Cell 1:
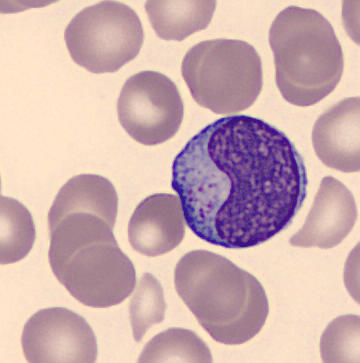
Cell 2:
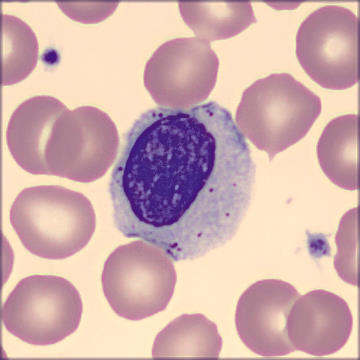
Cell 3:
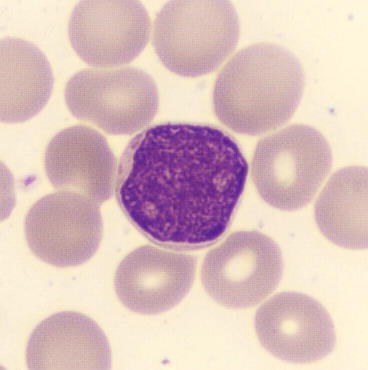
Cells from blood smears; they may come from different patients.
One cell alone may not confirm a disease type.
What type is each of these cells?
Cell 1: large granular lymphocyte
Cell 2: large granular lymphocyte
Cell 3: myeloblast